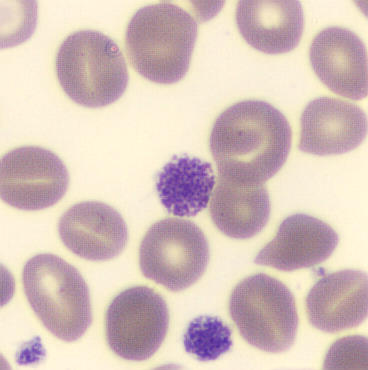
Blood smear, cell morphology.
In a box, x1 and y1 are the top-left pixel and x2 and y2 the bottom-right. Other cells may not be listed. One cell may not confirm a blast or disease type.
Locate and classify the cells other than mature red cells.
Giant platelet: x1=153 y1=154 x2=216 y2=218